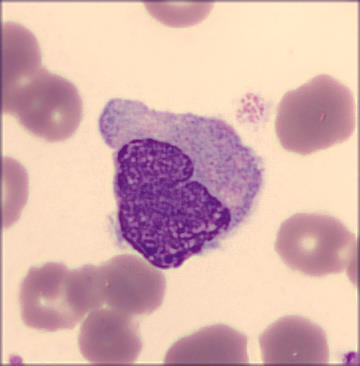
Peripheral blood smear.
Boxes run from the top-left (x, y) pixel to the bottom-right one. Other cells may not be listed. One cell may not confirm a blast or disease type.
Monocyte: (104, 103) to (265, 270)